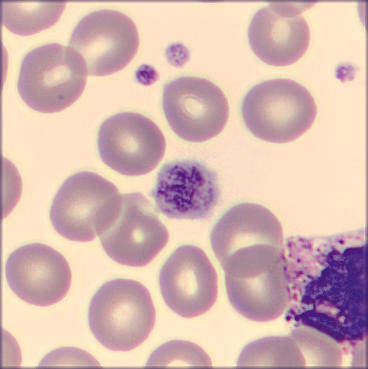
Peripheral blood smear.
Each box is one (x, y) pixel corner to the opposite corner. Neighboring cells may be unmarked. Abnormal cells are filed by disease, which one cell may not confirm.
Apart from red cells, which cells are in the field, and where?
Giant platelet: (152, 158) to (221, 220)
Basophil: (282, 205) to (368, 338)